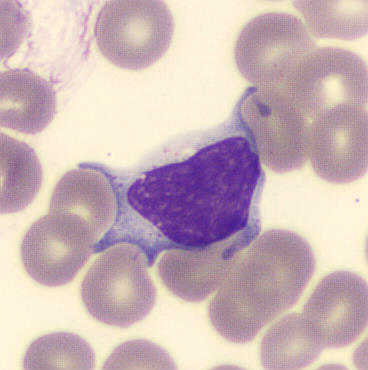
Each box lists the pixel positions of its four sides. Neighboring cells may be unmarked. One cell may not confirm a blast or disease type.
Stained blood film.
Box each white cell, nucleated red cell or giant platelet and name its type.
Hyperbasophilic/activated lymphocyte: left=122, top=92, right=272, bottom=264